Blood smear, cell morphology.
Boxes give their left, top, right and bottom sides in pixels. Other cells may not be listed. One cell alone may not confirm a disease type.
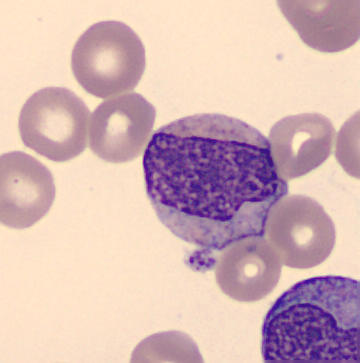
left=139, top=111, right=286, bottom=251: metamyelocyte